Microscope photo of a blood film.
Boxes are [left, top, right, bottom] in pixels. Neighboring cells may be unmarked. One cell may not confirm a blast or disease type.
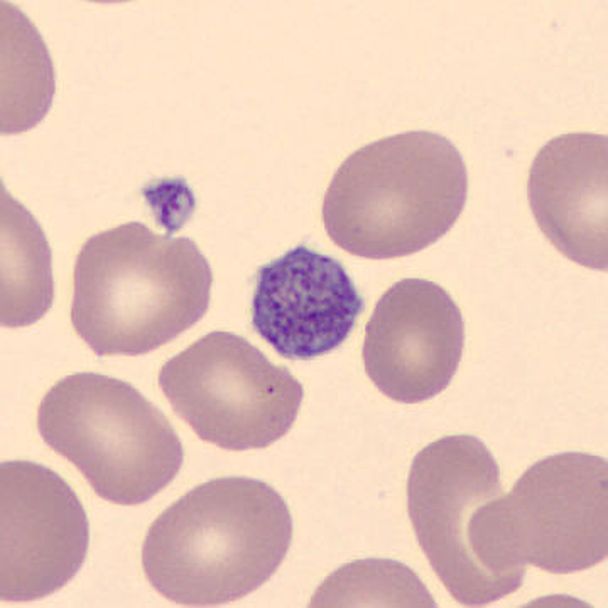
Giant platelet: [249, 247, 362, 358]